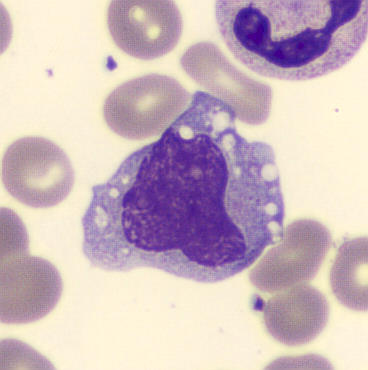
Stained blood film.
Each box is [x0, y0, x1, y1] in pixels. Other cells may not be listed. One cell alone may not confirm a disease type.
[81, 91, 284, 287]: monocyte